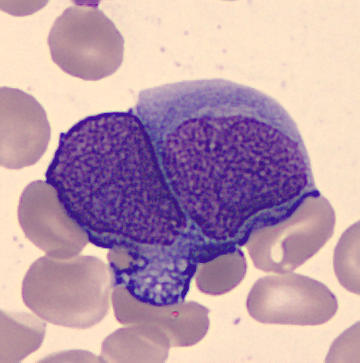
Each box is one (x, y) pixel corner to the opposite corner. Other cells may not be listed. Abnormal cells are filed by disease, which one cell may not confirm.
Peripheral blood smear.
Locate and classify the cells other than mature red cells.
Myeloblast: (47, 104) to (142, 248)
Myeloblast: (152, 44) to (360, 289)